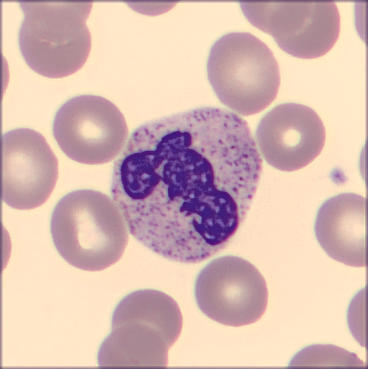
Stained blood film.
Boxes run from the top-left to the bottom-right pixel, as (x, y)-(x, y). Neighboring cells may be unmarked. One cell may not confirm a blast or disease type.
Neutrophil: (110, 106)-(262, 265)